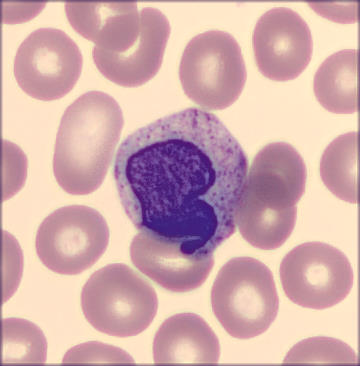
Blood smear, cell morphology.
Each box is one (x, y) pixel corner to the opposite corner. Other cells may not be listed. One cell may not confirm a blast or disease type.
(113, 105) to (248, 286): metamyelocyte